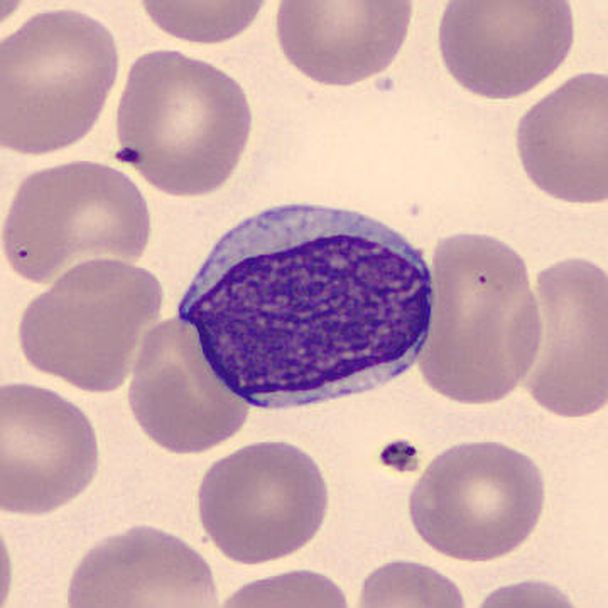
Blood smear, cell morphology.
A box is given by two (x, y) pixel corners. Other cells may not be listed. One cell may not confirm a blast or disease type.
(176, 201)-(435, 411): marginal zone lymphoma cell